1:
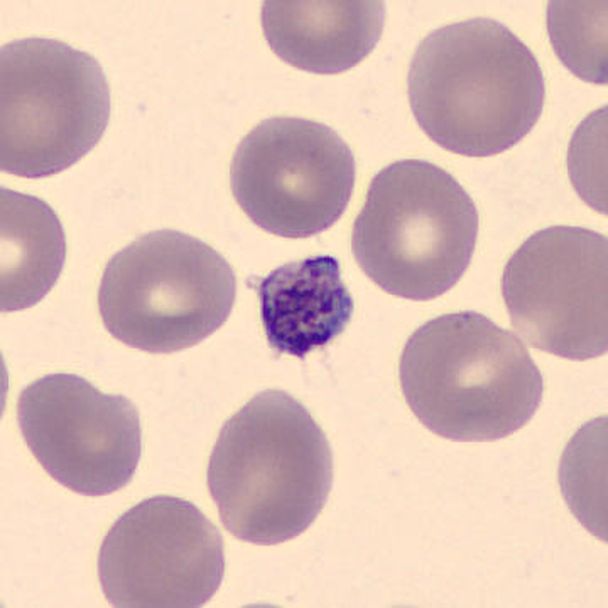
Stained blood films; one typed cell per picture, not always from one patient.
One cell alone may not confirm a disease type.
Giant platelet.
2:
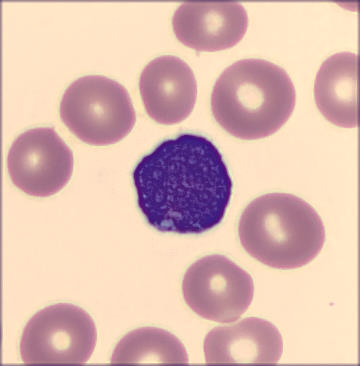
Lymphoblast.